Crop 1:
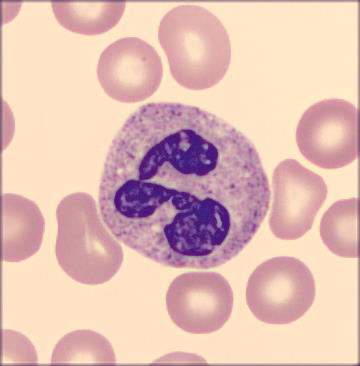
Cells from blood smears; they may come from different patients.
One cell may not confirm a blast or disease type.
Neutrophil.
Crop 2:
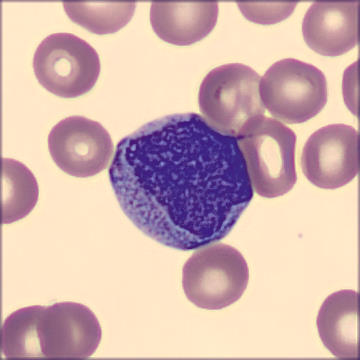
Acute promyelocytic leukemia (AML-M3) cell.
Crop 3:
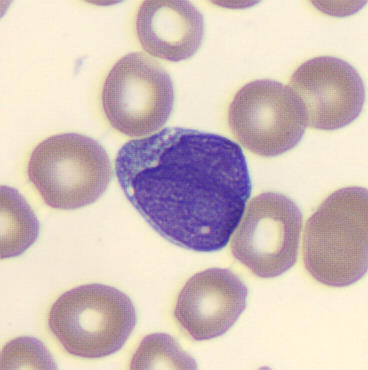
Myeloblast.
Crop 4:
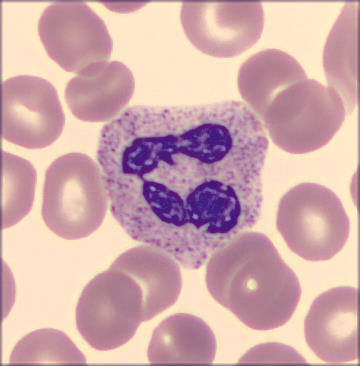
Neutrophil.
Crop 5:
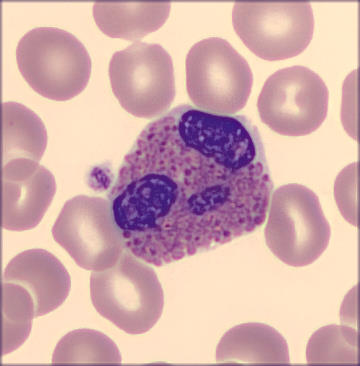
Eosinophil.
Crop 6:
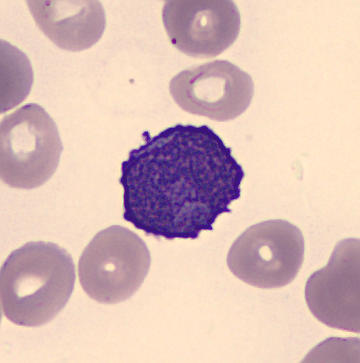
Acute promyelocytic leukemia (AML-M3) cell.